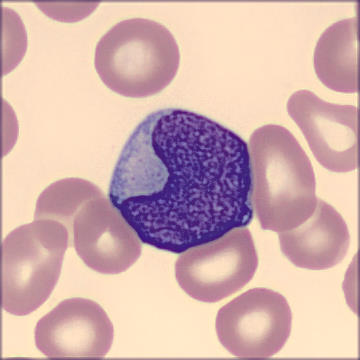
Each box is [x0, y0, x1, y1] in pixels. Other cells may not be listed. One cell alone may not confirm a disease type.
Blood smear, cell morphology.
Myeloblast: [108, 104, 253, 252]